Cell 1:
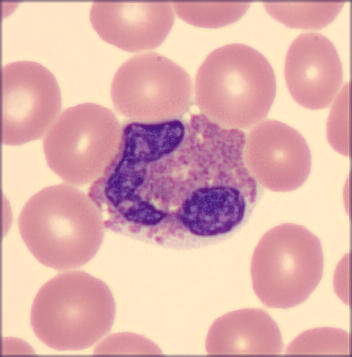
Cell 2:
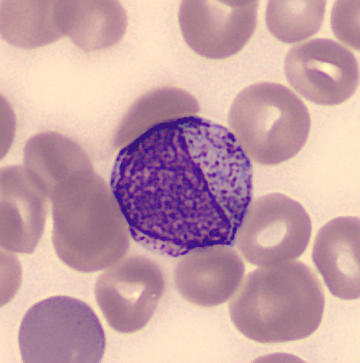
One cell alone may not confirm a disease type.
Stained blood films; one typed cell per picture, not always from one patient.
Cell 1: eosinophil
Cell 2: myelocyte